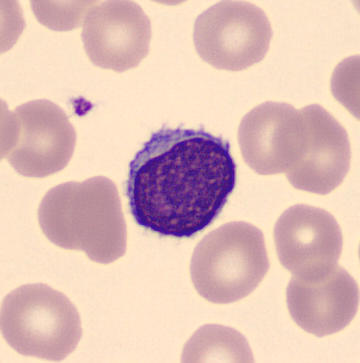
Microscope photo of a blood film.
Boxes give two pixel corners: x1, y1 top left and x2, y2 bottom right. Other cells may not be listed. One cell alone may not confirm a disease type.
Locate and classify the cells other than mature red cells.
Marginal zone lymphoma cell: x1=125 y1=123 x2=237 y2=239